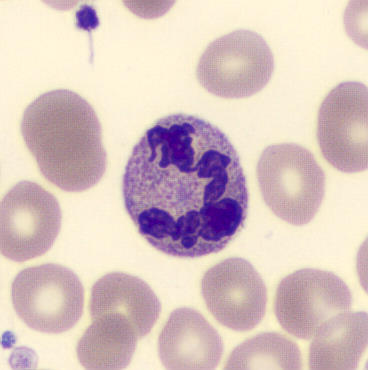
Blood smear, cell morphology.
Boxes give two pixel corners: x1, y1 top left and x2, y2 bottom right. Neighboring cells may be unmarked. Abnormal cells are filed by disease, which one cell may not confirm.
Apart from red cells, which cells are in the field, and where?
Neutrophil: x1=119 y1=109 x2=252 y2=260